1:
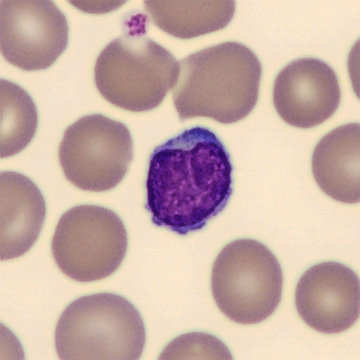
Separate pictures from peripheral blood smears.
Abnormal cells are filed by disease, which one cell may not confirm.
Follicular lymphoma cell.
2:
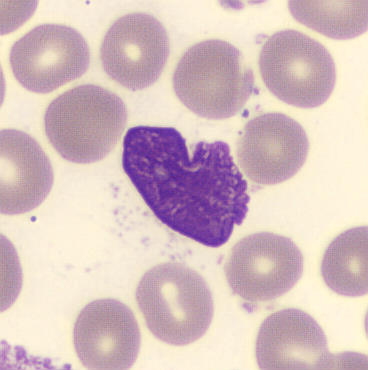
Lysed cell.